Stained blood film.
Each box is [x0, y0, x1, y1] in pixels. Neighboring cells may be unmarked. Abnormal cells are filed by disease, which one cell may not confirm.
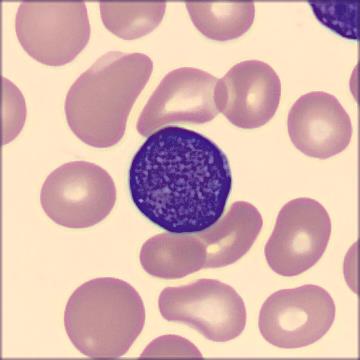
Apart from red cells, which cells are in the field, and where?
Undifferentiated blast: [126, 124, 234, 234]